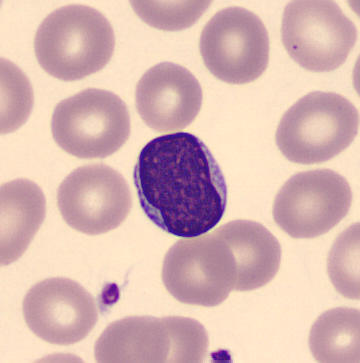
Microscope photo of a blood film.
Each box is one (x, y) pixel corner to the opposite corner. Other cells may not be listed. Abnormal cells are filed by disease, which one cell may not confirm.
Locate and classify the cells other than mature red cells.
Chronic lymphocytic leukemia cell: (132, 131) to (228, 238)